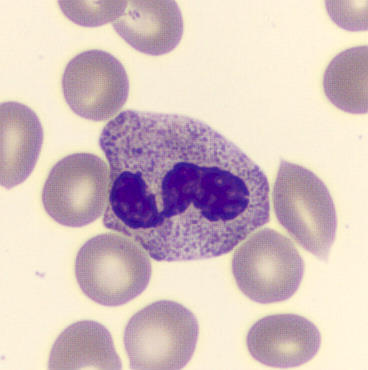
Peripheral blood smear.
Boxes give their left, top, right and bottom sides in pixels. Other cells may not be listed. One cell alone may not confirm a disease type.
Neutrophil: left=94, top=104, right=271, bottom=264